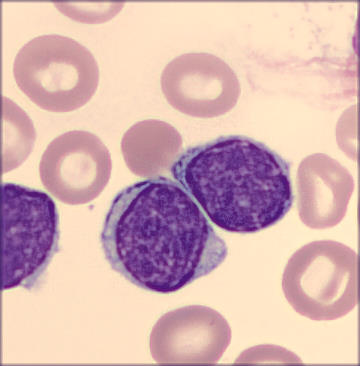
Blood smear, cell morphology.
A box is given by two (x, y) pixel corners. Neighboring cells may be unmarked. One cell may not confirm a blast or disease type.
Chronic lymphocytic leukemia cell: (0, 180)-(59, 291)
Chronic lymphocytic leukemia cell: (100, 173)-(224, 293)
Chronic lymphocytic leukemia cell: (173, 132)-(293, 236)
3 cells are marked: chronic lymphocytic leukemia cell (3).